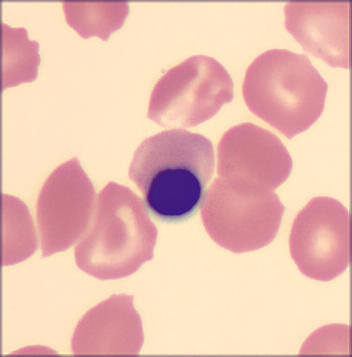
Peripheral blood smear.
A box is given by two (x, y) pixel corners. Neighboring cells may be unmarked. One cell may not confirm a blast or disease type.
Erythroblast: (127, 128)-(214, 220)